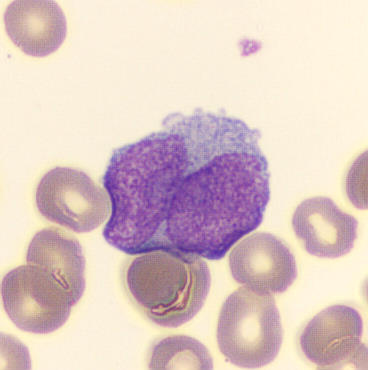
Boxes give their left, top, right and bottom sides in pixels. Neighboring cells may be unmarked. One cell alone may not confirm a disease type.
Stained blood film.
Acute promyelocytic leukemia (AML-M3) cell: left=97, top=108, right=276, bottom=266